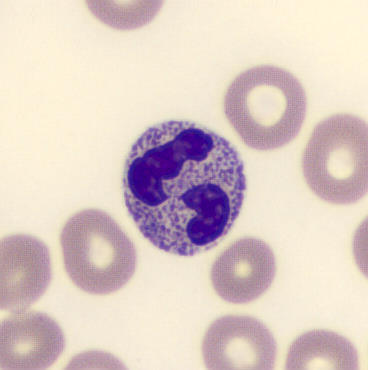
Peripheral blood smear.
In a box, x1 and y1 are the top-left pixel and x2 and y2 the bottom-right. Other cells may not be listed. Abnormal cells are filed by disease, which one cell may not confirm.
x1=121 y1=117 x2=249 y2=260: neutrophil